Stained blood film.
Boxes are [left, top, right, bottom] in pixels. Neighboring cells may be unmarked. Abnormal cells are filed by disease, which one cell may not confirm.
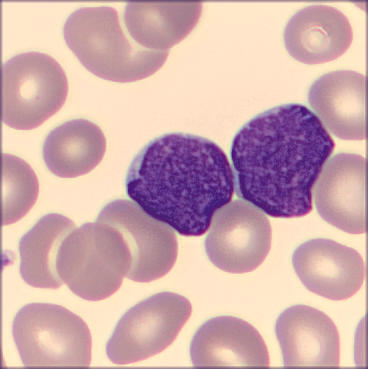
Lymphoblast: [124, 130, 236, 237]
Lymphoblast: [230, 101, 332, 218]